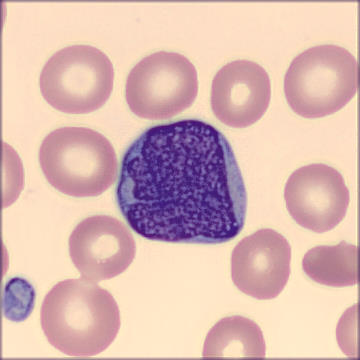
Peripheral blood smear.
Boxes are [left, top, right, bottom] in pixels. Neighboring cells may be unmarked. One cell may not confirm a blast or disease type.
[115, 116, 250, 247]: undifferentiated blast